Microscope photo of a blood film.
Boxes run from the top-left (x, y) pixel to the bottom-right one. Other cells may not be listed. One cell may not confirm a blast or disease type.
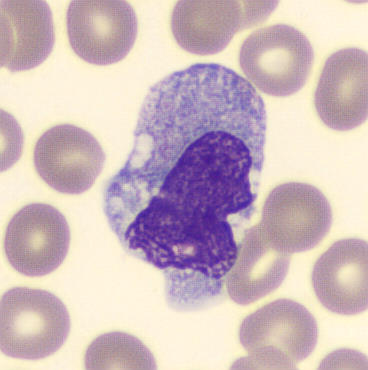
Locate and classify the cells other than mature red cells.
Monocyte: (101, 61) to (269, 310)